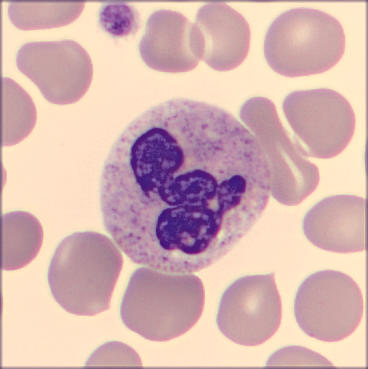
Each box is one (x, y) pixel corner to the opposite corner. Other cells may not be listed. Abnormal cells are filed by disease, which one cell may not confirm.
Microscope photo of a blood film.
Neutrophil: (96, 97) to (270, 276)